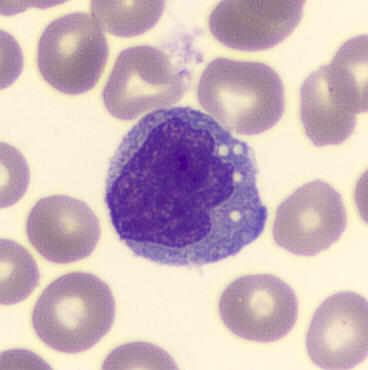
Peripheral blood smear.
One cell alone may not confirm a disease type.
Classified as a monocyte.